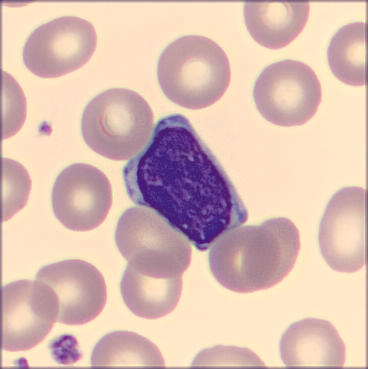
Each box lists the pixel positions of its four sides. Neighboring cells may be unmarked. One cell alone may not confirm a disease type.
Peripheral blood smear.
Chronic lymphocytic leukemia cell: left=124, top=112, right=247, bottom=251